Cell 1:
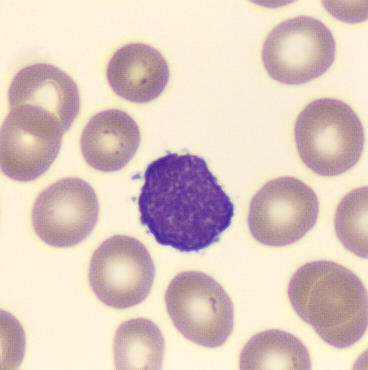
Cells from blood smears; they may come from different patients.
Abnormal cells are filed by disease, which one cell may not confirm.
Lymphoblast.
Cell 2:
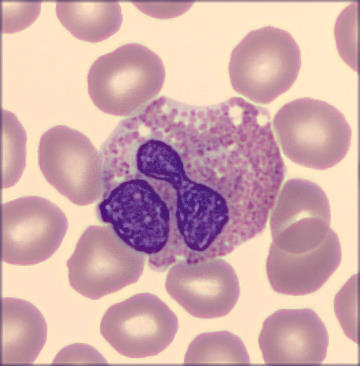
Eosinophil.
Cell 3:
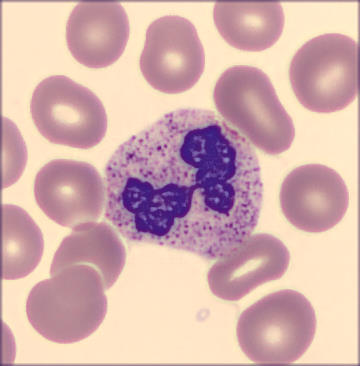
Neutrophil.